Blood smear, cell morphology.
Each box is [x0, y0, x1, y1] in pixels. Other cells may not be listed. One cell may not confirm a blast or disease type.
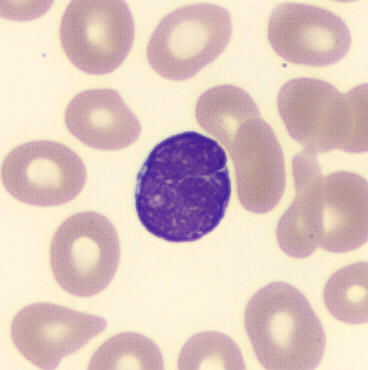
[133, 128, 231, 244]: mantle cell lymphoma cell